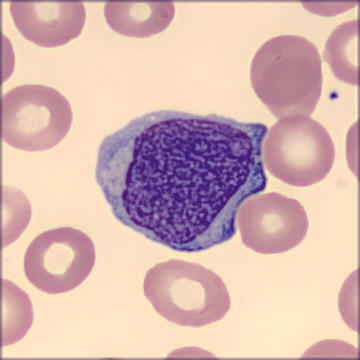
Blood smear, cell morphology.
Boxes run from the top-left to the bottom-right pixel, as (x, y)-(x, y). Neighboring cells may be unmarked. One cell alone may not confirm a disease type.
Undifferentiated blast: (96, 105)-(269, 252)